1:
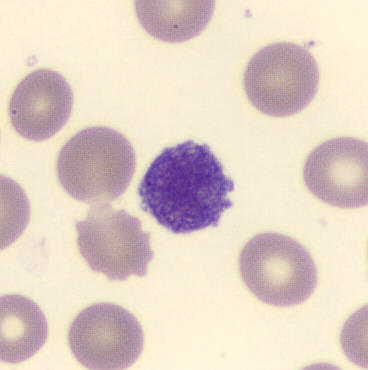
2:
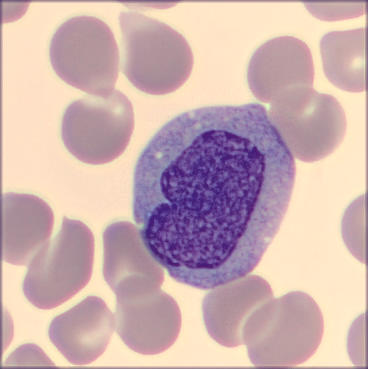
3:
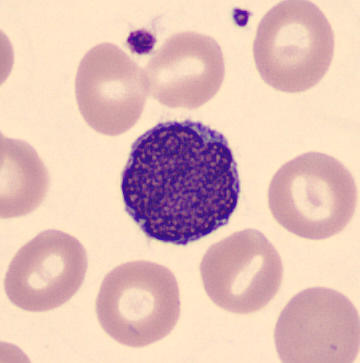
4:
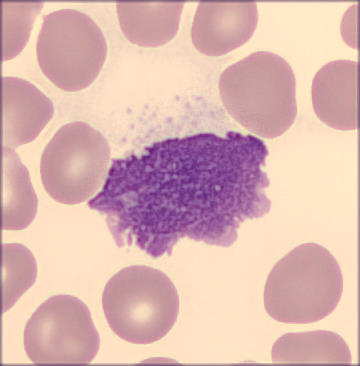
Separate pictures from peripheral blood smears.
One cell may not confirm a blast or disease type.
1: giant platelet
2: monocyte
3: marginal zone lymphoma cell
4: lysed cell